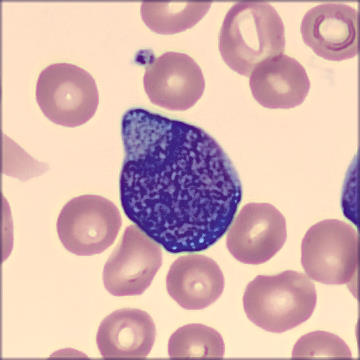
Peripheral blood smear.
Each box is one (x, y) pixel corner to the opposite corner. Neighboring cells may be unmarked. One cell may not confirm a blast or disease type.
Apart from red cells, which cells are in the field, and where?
Lymphoblast: (119, 108) to (245, 254)